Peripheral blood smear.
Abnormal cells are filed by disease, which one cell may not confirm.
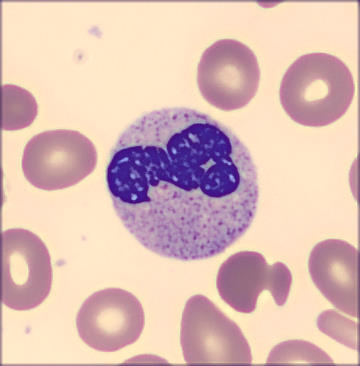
Neutrophil.